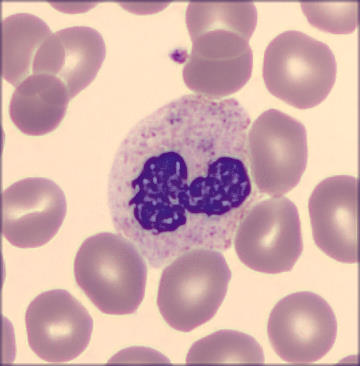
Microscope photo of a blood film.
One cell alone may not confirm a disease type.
Neutrophil.